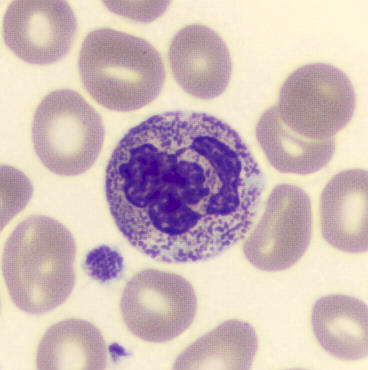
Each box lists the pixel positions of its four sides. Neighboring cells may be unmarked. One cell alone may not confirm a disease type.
Blood smear, cell morphology.
Neutrophil: left=100, top=107, right=264, bottom=267